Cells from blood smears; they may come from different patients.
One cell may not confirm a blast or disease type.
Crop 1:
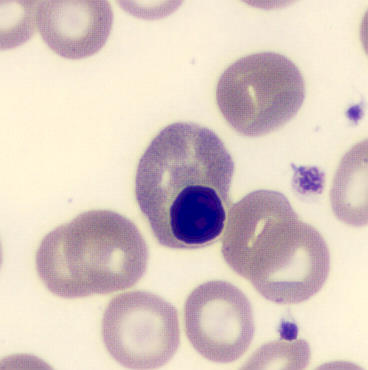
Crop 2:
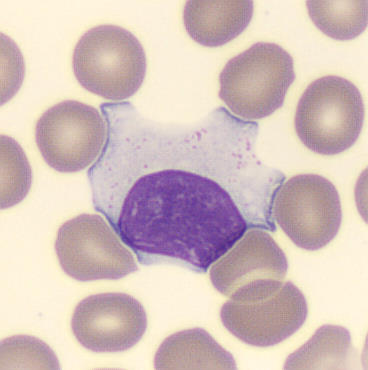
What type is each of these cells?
Crop 1: erythroblast
Crop 2: large granular lymphocyte